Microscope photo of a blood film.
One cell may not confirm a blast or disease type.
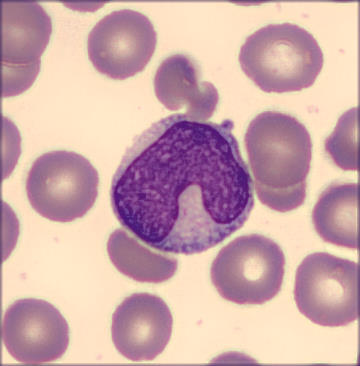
Hyperbasophilic/activated lymphocyte.